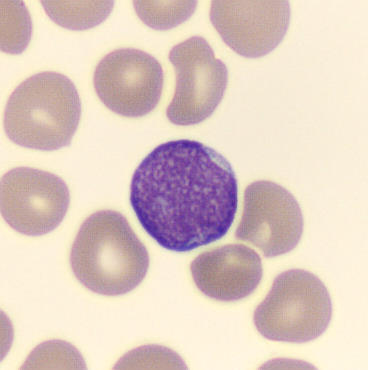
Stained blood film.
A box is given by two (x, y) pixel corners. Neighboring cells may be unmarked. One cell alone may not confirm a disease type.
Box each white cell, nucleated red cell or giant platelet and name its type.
Undifferentiated blast: (128, 136)-(241, 253)